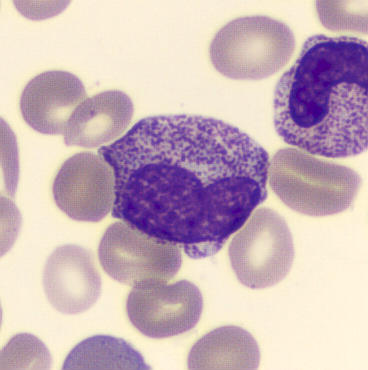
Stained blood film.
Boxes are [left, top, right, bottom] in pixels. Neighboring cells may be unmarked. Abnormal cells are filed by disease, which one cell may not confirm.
Metamyelocyte: [98, 107, 271, 258]